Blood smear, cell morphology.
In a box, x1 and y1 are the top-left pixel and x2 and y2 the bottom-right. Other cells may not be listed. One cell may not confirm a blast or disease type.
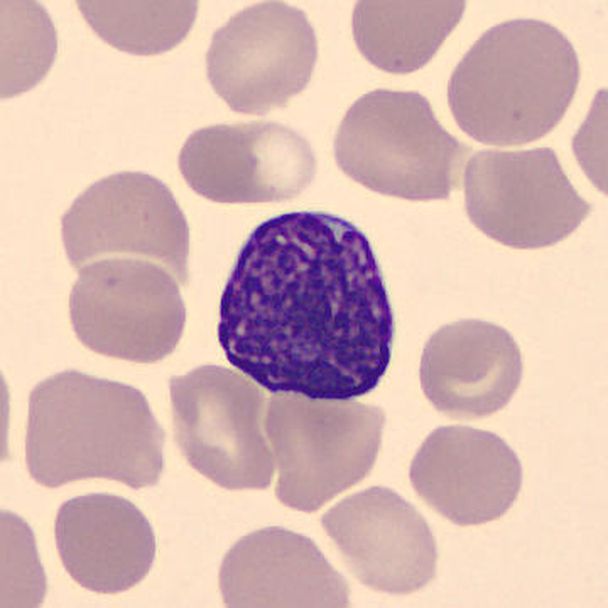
Follicular lymphoma cell: x1=214 y1=204 x2=400 y2=398